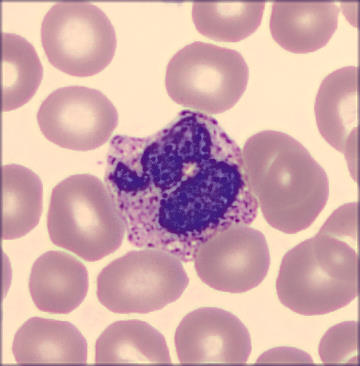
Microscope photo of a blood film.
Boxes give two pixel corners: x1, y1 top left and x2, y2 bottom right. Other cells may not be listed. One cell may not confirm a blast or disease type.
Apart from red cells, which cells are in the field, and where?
Basophil: x1=103 y1=109 x2=256 y2=263